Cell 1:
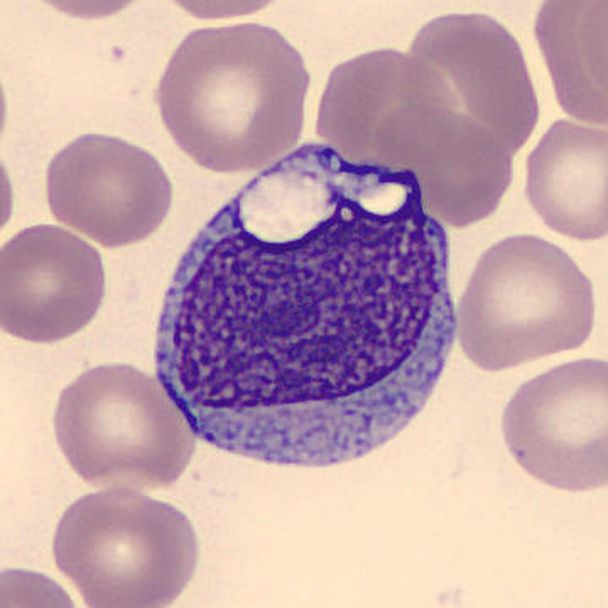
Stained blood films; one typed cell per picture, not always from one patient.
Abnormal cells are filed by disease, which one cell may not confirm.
Monoblast.
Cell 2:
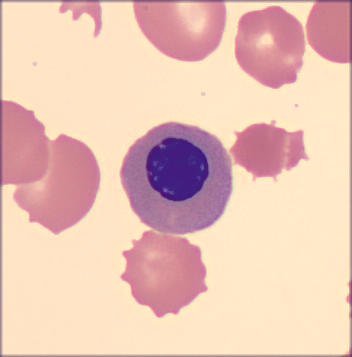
Erythroblast.
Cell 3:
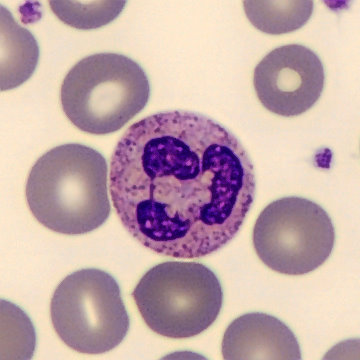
Neutrophil.
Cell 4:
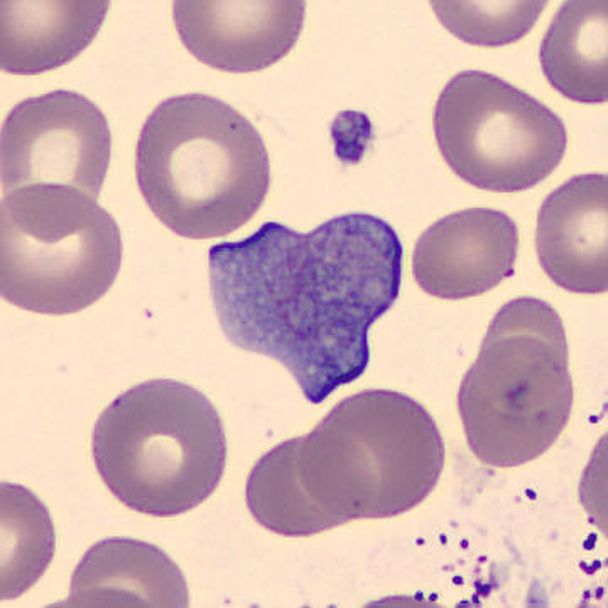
Giant platelet.